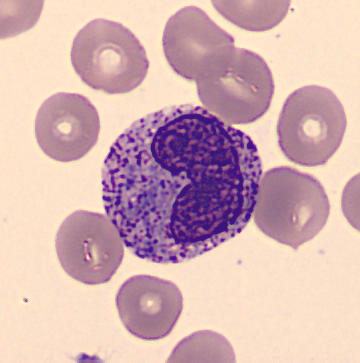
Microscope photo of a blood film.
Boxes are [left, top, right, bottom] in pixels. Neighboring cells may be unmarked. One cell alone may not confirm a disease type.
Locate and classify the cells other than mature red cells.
Metamyelocyte: [99, 102, 262, 265]